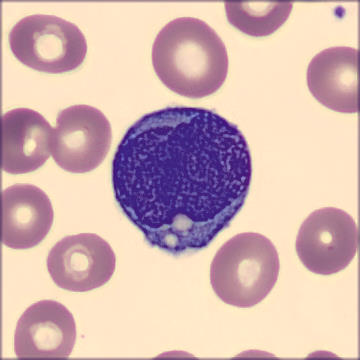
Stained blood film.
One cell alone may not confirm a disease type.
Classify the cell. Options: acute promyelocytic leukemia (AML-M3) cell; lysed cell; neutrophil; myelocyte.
This is an acute promyelocytic leukemia (AML-M3) cell.